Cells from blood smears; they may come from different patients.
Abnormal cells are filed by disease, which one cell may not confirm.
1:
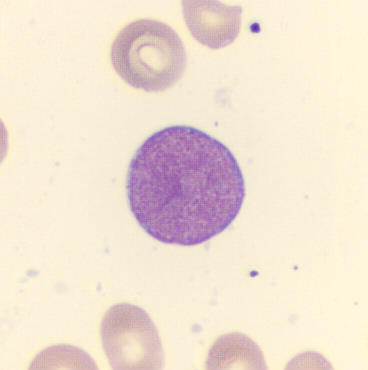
Lymphoblast.
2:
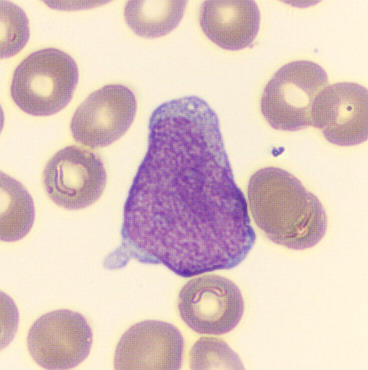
Acute promyelocytic leukemia (AML-M3) cell.